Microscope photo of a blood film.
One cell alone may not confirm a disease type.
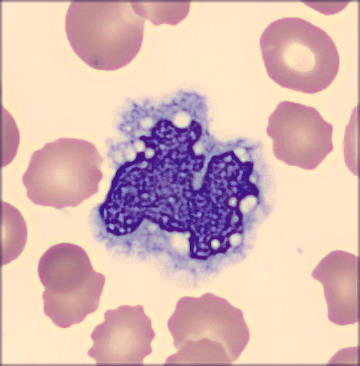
Monocyte.